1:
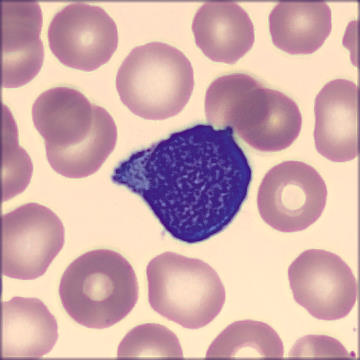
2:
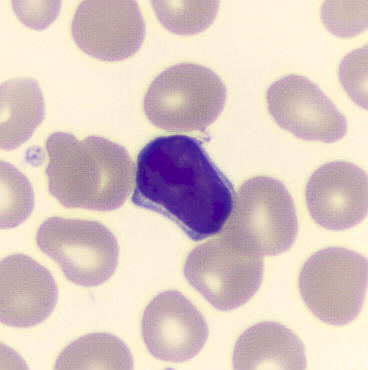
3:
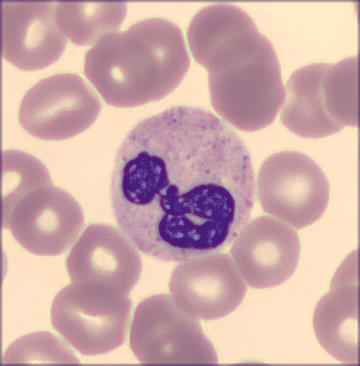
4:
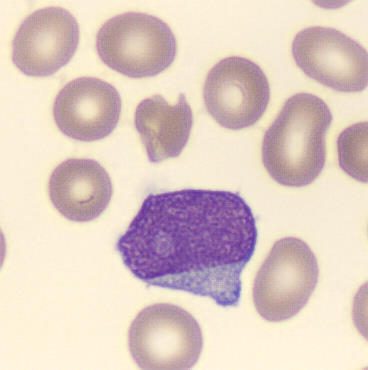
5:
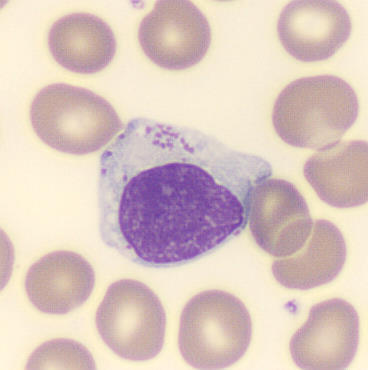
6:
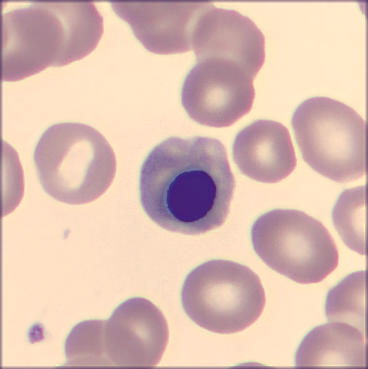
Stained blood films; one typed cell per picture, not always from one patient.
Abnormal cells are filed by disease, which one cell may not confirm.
1: lymphoblast
2: chronic lymphocytic leukemia cell
3: neutrophil
4: undifferentiated blast
5: large granular lymphocyte
6: erythroblast